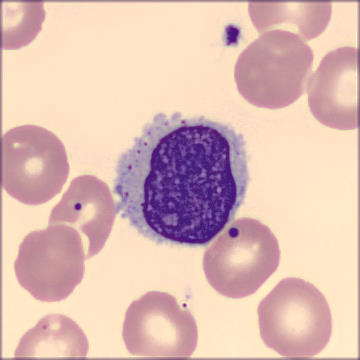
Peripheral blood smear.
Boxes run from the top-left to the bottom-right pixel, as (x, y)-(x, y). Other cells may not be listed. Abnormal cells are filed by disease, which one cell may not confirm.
(114, 110)-(252, 248): large granular lymphocyte